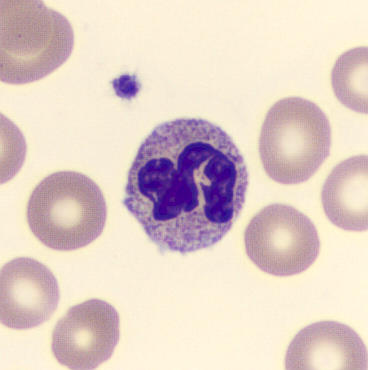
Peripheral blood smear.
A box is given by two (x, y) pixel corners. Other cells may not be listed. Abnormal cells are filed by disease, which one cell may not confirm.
Neutrophil: (123, 116)-(252, 258)